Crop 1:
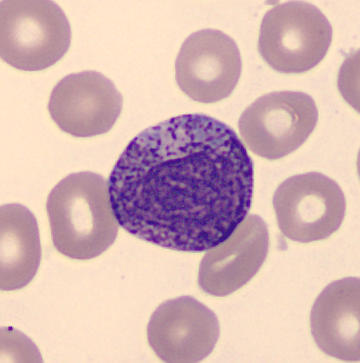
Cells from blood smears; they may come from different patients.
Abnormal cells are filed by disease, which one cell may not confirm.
Myelocyte.
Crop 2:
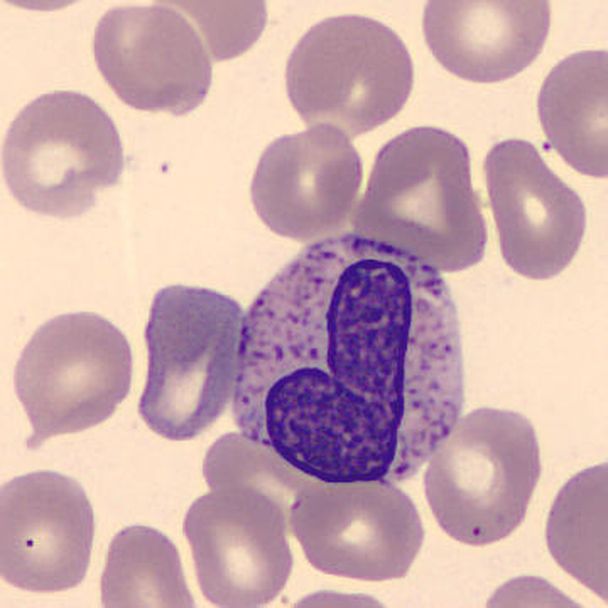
Metamyelocyte.
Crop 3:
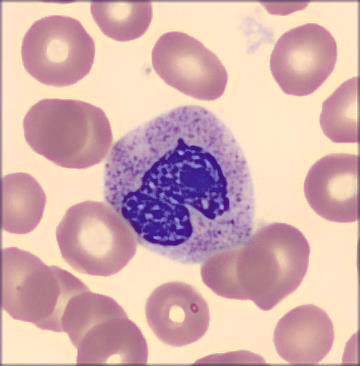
Neutrophil.
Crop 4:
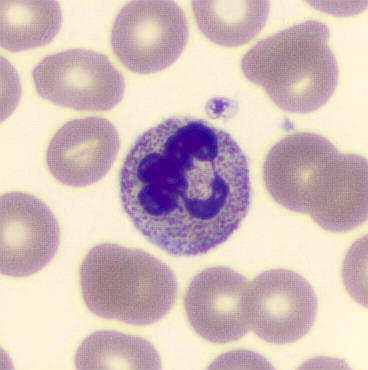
Neutrophil.
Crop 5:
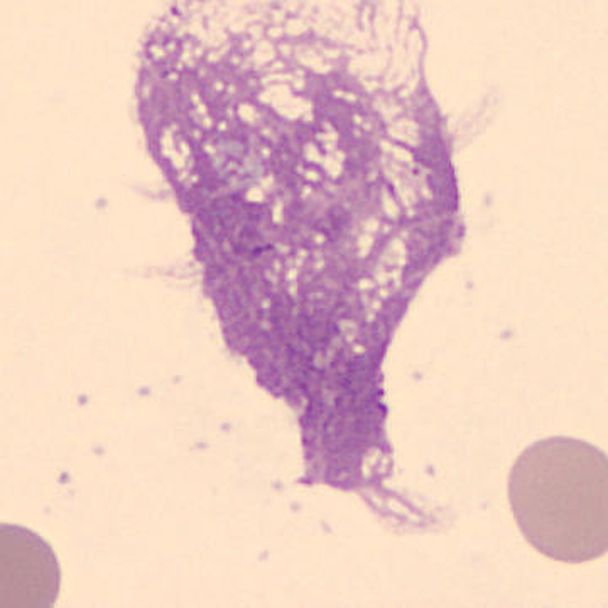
Lysed cell.
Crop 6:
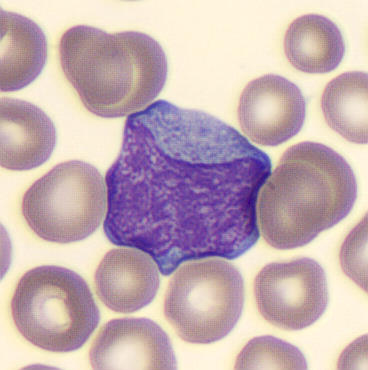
Myeloblast.